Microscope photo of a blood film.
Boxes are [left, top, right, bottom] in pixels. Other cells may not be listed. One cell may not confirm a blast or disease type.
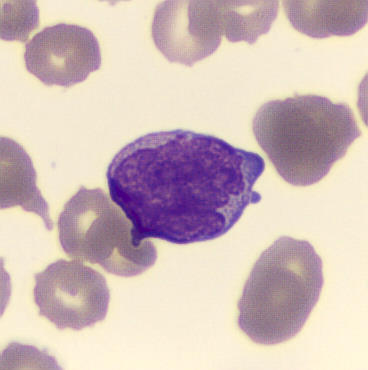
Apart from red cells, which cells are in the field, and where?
Acute promyelocytic leukemia (AML-M3) cell: [105, 125, 264, 245]